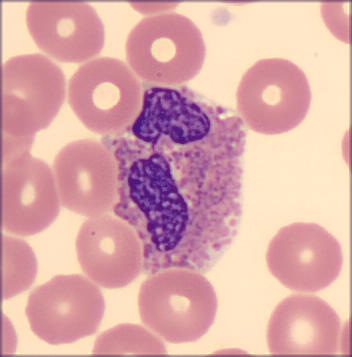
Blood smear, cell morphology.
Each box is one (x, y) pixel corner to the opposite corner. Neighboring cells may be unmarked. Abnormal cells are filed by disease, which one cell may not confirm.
Eosinophil: (108, 81) to (247, 280)